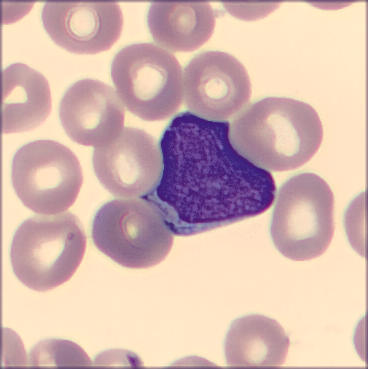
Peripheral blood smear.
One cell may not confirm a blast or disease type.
Classified as an undifferentiated blast.